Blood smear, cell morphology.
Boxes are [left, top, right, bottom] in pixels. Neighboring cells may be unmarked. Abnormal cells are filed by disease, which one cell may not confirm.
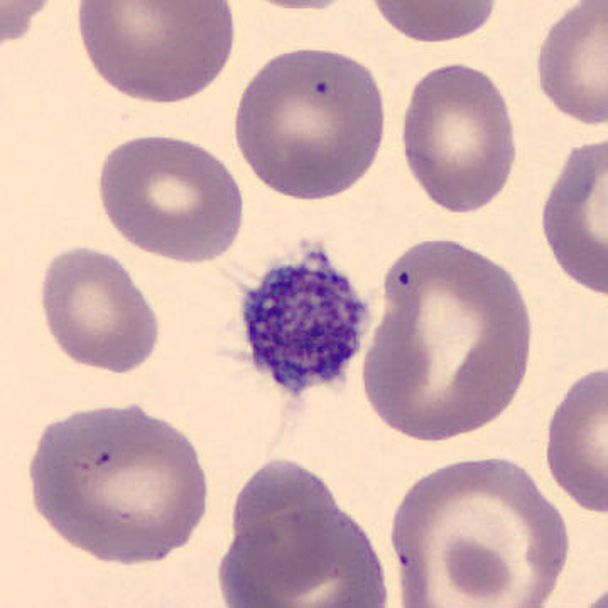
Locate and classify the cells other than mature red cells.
Giant platelet: [239, 238, 366, 395]